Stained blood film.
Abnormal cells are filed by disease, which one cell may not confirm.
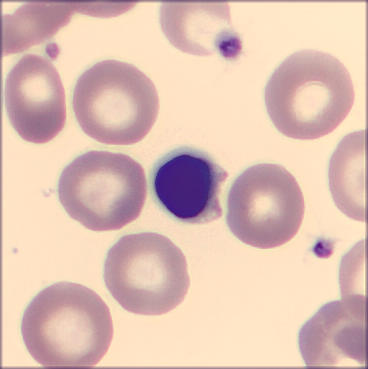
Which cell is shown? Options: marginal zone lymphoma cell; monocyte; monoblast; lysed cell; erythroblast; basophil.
The cell is an erythroblast.